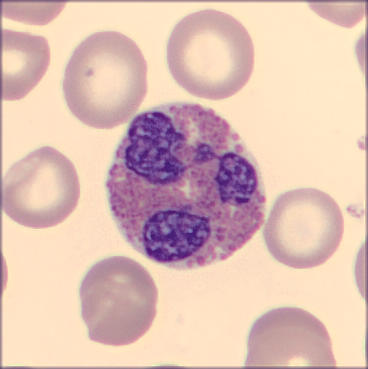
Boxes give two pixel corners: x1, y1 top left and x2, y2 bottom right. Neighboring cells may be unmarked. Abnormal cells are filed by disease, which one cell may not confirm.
Blood smear, cell morphology.
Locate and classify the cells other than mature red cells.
Eosinophil: x1=103 y1=101 x2=265 y2=270